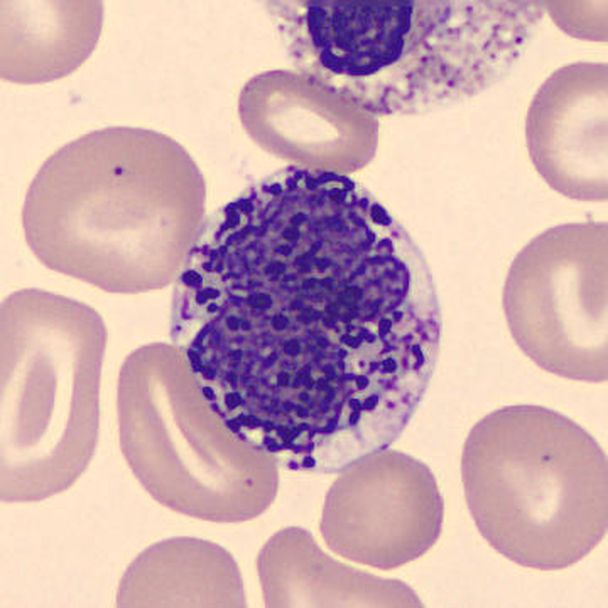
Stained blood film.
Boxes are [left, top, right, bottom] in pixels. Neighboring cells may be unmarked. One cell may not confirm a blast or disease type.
Basophil: [169, 161, 447, 475]